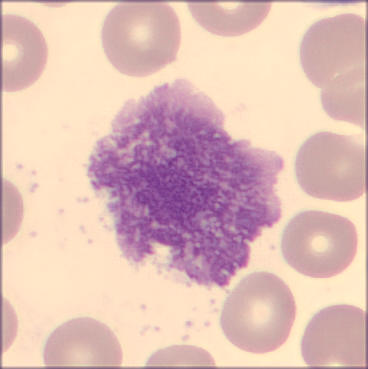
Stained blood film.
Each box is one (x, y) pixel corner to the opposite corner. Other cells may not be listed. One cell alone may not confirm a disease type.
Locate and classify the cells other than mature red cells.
Lysed cell: (86, 81) to (277, 292)